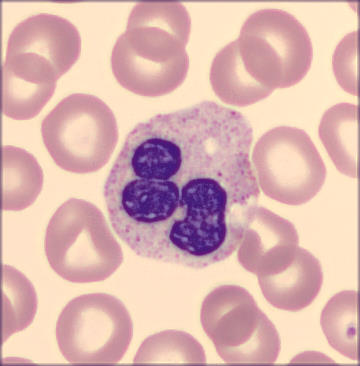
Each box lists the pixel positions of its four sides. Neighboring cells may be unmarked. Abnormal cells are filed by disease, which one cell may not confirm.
Blood smear, cell morphology.
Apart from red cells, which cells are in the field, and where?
Neutrophil: left=101, top=101, right=257, bottom=271